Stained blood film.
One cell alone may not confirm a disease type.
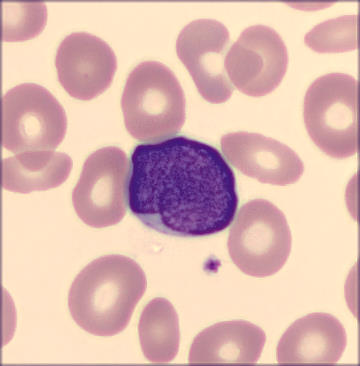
Classified as a lymphoblast.